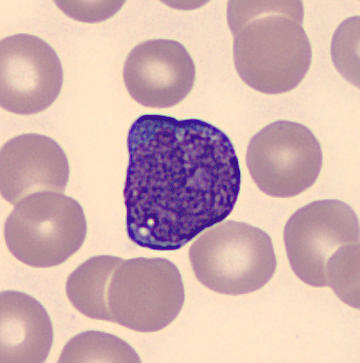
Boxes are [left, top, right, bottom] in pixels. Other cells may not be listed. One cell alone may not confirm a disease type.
Stained blood film.
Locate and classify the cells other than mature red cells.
Lymphoblast: [121, 112, 242, 253]